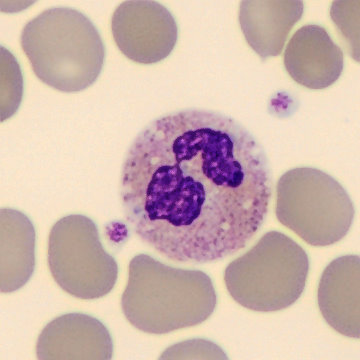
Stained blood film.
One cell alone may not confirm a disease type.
Classified as a neutrophil.